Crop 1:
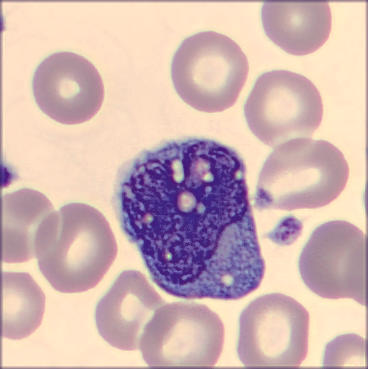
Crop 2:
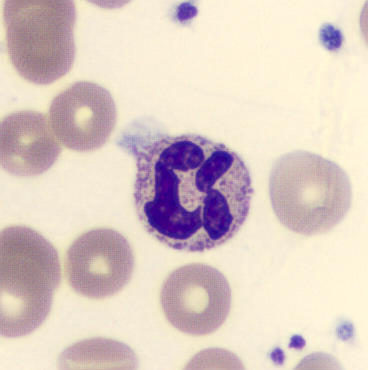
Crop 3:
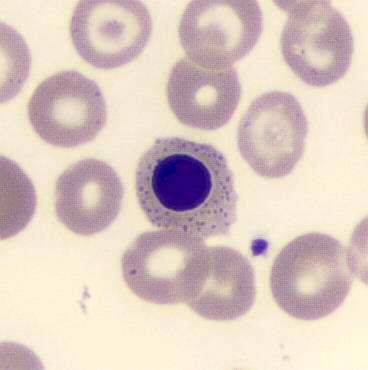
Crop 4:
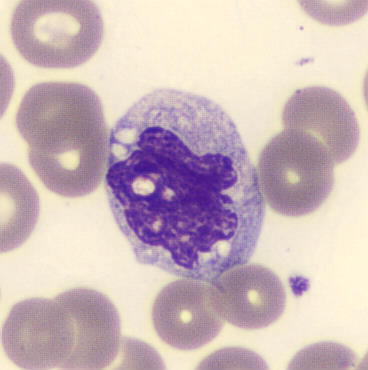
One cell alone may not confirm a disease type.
Separate pictures from peripheral blood smears.
Crop 1: monocyte
Crop 2: neutrophil
Crop 3: erythroblast
Crop 4: monocyte